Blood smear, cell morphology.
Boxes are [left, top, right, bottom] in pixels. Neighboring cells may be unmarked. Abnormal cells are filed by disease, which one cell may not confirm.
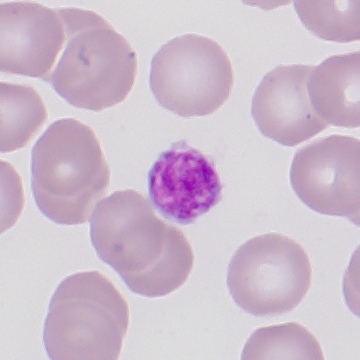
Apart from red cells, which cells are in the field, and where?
Giant platelet: [145, 140, 225, 223]